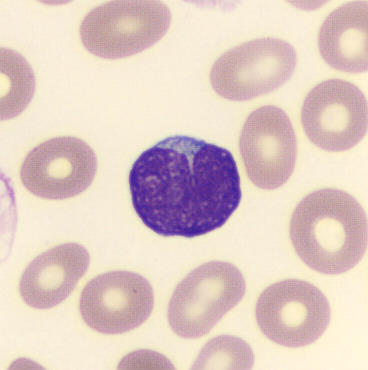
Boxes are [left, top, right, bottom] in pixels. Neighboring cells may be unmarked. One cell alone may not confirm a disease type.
Stained blood film.
[126, 132, 243, 240]: mantle cell lymphoma cell